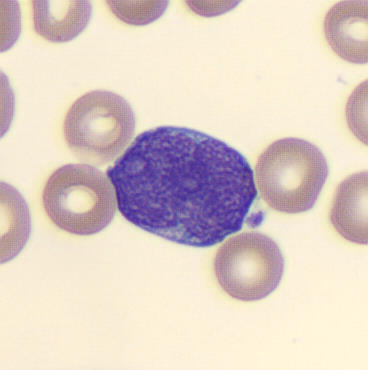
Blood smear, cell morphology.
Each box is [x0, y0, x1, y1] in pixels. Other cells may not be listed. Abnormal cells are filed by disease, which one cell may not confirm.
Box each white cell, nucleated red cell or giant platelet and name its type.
Undifferentiated blast: [103, 120, 260, 251]